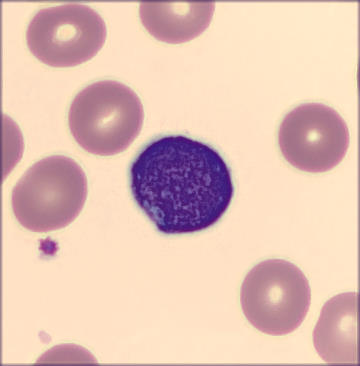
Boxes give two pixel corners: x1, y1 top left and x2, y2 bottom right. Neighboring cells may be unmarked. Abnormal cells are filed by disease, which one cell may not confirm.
Blood smear, cell morphology.
Lymphoblast: x1=126 y1=132 x2=235 y2=236